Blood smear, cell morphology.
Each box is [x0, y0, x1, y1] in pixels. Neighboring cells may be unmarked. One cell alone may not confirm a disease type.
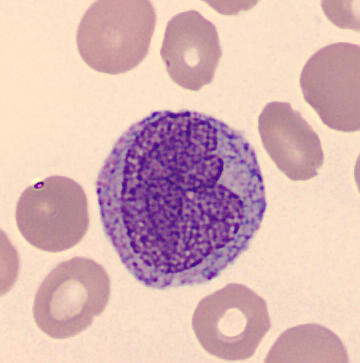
Monoblast: [93, 105, 266, 290]